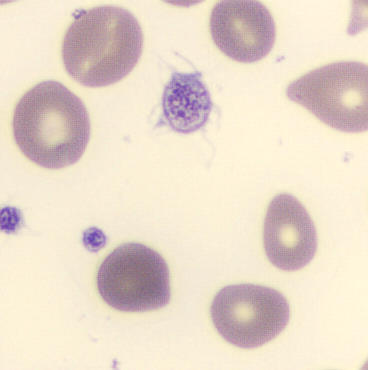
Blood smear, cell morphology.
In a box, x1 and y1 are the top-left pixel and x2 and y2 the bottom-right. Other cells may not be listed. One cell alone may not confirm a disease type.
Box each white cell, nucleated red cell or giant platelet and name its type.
Giant platelet: x1=146 y1=48 x2=223 y2=149